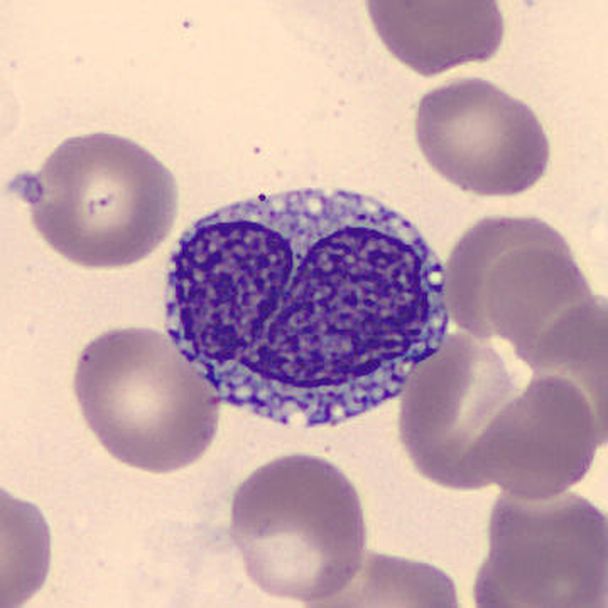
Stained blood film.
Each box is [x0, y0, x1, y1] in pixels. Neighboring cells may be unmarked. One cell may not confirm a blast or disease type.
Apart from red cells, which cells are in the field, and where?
Monocyte: [161, 181, 452, 430]